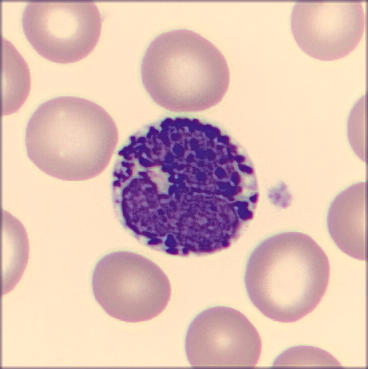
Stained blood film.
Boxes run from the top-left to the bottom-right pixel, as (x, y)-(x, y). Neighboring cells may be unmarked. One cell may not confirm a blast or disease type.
Basophil: (107, 113)-(259, 260)